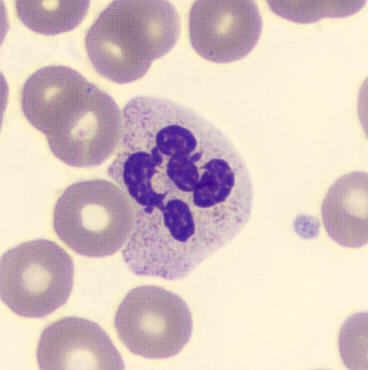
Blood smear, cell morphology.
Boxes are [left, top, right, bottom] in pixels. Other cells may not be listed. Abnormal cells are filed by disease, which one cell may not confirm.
Neutrophil: [105, 95, 257, 281]